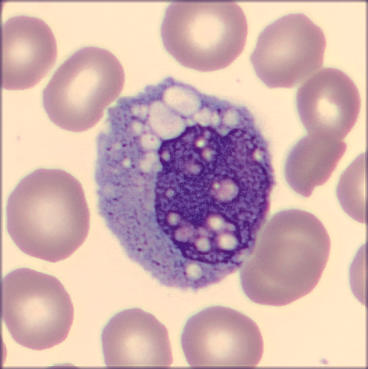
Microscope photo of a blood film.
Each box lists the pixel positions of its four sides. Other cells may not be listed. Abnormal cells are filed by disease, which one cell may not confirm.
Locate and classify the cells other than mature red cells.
Monocyte: left=91, top=73, right=273, bottom=294